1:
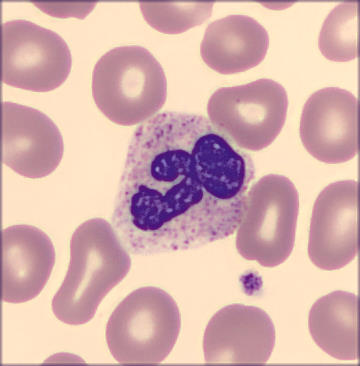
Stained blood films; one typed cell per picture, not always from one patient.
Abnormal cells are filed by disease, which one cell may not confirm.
Neutrophil.
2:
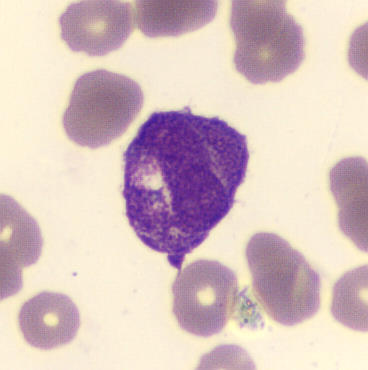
Acute promyelocytic leukemia (AML-M3) cell.
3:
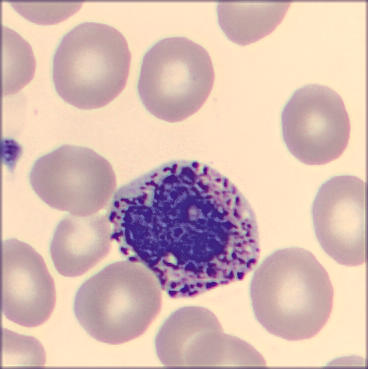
Basophil.